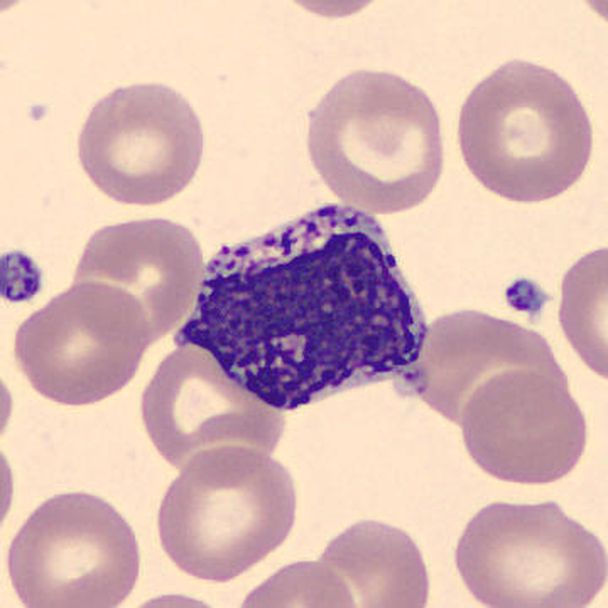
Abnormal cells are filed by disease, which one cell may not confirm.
Microscope photo of a blood film.
Cell type: basophil.